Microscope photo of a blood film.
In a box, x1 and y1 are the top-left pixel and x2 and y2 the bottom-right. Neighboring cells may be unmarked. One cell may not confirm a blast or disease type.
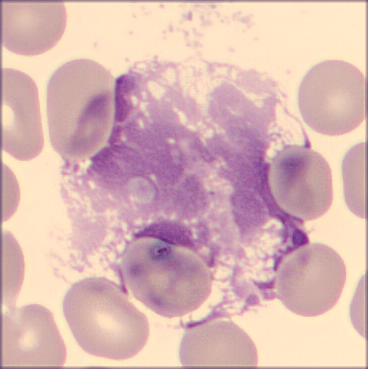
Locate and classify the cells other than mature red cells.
Lysed cell: x1=68 y1=68 x2=271 y2=297